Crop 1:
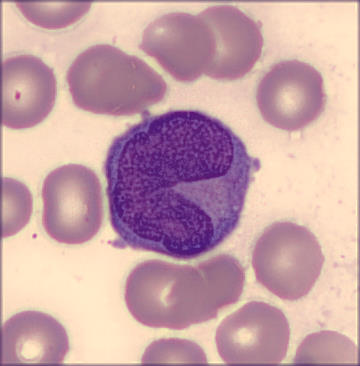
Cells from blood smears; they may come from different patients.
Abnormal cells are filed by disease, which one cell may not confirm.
Acute promyelocytic leukemia (AML-M3) cell.
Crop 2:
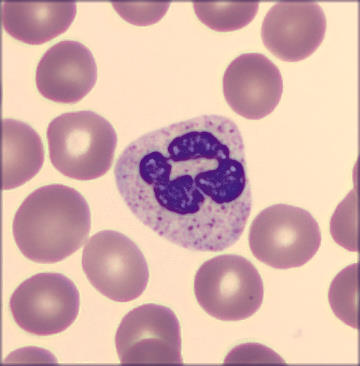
Neutrophil.
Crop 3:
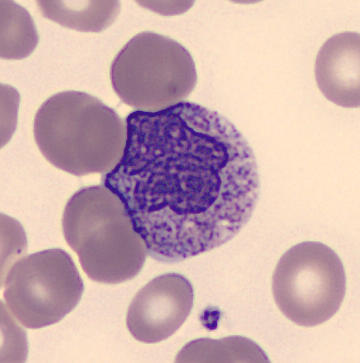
Myelocyte.
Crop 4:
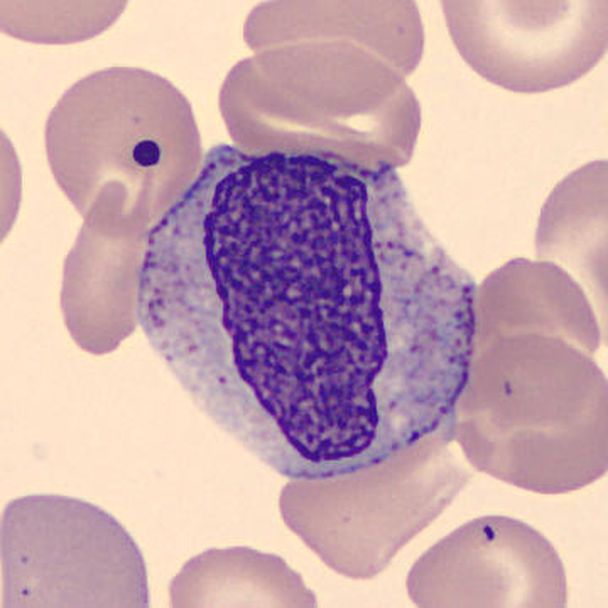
Large granular lymphocyte.